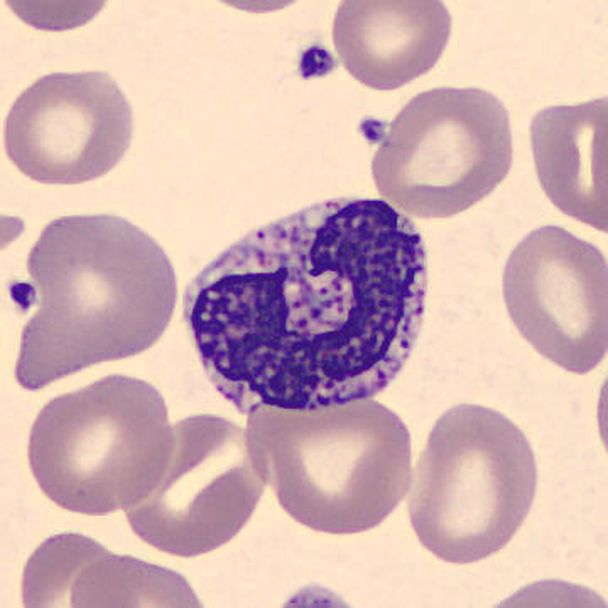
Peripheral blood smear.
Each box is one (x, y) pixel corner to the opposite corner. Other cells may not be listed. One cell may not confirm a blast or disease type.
(183, 192) to (434, 422): basophil